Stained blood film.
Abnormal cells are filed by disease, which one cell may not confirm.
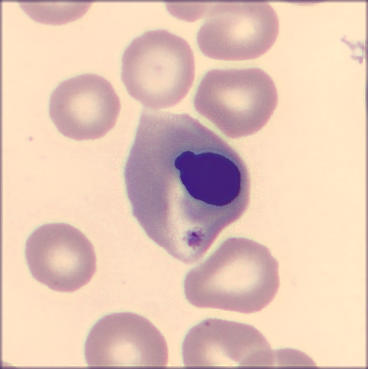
Erythroblast.